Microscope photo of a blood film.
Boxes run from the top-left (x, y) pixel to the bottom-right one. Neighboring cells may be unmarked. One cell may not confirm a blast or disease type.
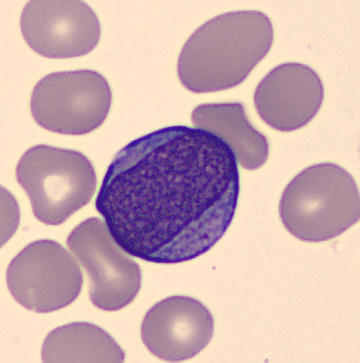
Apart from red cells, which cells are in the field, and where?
Myeloblast: (94, 122) to (242, 263)